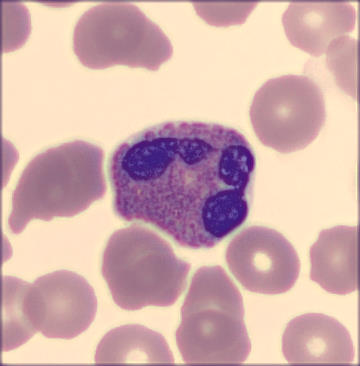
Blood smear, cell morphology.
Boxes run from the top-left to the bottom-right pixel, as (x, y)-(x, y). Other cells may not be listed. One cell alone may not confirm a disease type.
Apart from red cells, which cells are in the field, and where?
Eosinophil: (109, 116)-(257, 250)